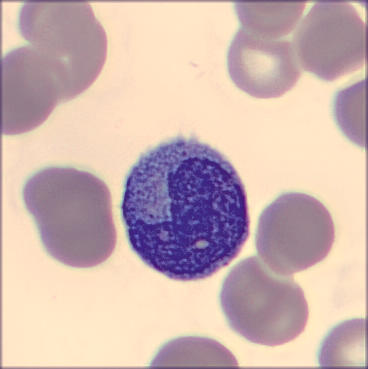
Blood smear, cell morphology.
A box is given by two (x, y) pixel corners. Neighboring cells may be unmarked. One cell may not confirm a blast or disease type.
(117, 136)-(251, 282): monocyte